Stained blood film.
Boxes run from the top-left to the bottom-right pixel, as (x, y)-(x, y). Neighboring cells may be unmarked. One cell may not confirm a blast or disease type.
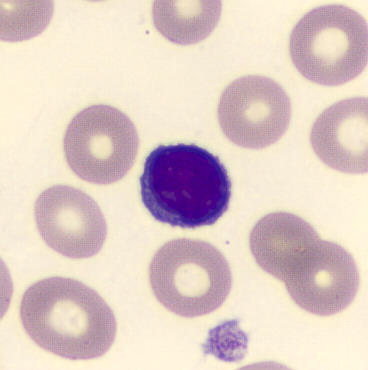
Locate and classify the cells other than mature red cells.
Lymphocyte: (137, 140)-(234, 229)